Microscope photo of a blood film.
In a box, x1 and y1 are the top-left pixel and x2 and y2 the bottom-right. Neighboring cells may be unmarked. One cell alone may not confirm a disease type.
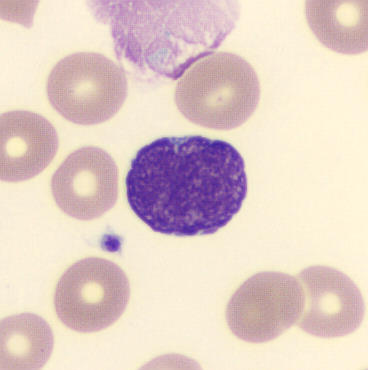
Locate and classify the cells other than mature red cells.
Mantle cell lymphoma cell: x1=83 y1=0 x2=226 y2=103
Mantle cell lymphoma cell: x1=124 y1=132 x2=250 y2=239